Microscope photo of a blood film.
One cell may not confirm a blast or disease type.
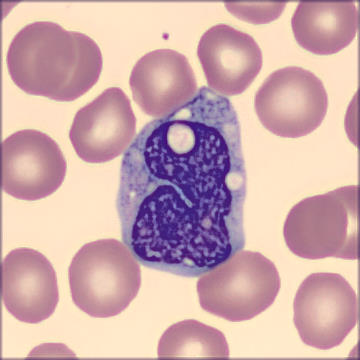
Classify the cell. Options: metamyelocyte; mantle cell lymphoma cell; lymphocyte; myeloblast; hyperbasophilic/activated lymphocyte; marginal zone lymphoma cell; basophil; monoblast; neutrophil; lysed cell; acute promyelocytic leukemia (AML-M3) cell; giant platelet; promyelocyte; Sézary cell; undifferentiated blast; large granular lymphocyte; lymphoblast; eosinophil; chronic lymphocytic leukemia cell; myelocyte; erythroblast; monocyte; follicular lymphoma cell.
This is a monocyte.